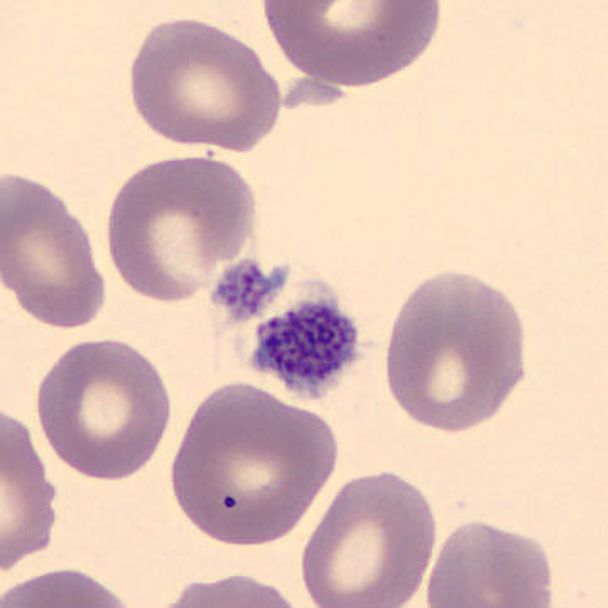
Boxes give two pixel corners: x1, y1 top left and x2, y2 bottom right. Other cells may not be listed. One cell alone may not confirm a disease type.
Microscope photo of a blood film.
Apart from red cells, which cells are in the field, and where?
Giant platelet: x1=238 y1=300 x2=382 y2=404